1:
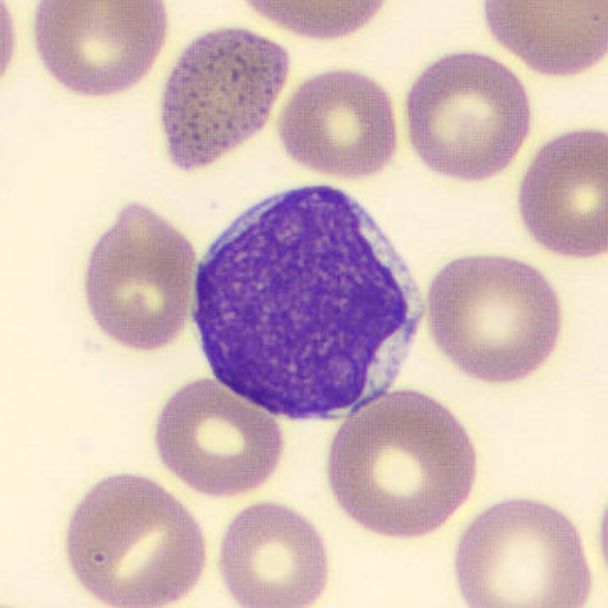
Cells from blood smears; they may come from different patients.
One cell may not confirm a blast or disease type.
Myeloblast.
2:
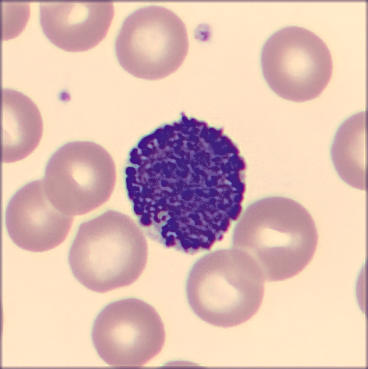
Basophil.